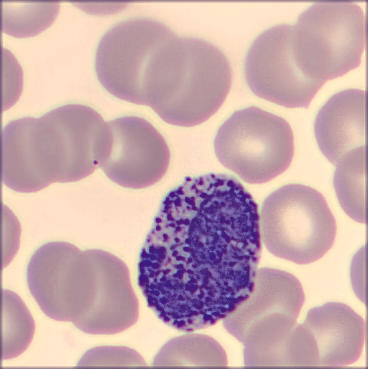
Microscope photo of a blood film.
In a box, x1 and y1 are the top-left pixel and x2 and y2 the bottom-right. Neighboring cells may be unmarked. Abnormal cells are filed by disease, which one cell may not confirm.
Basophil: x1=134 y1=172 x2=262 y2=331